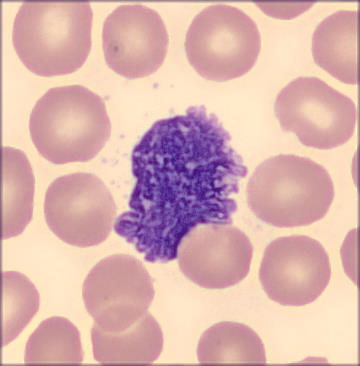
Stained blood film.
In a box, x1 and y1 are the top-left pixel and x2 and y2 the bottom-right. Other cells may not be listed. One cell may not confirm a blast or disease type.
Lysed cell: x1=113 y1=105 x2=246 y2=266